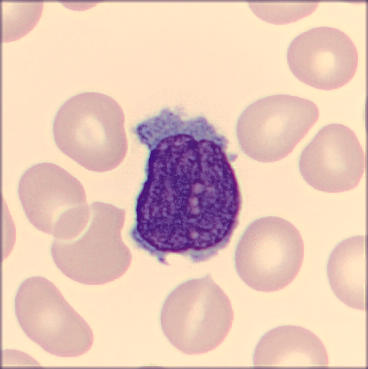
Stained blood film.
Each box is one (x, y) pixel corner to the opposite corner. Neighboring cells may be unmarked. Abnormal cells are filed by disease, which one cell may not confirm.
(129, 108) to (243, 264): Sézary cell